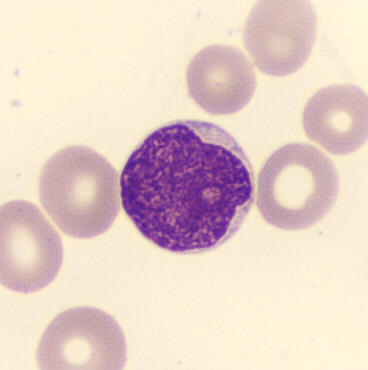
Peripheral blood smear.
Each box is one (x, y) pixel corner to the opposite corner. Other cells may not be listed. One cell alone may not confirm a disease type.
Myeloblast: (119, 117) to (257, 257)